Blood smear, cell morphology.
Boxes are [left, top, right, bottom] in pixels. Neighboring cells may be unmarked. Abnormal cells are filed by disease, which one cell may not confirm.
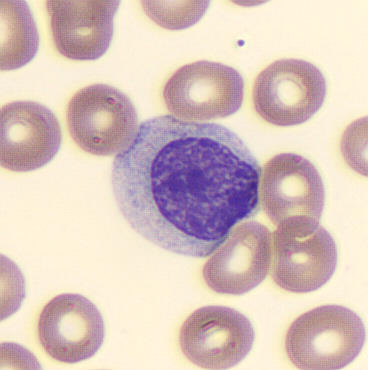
[109, 111, 264, 259]: myelocyte